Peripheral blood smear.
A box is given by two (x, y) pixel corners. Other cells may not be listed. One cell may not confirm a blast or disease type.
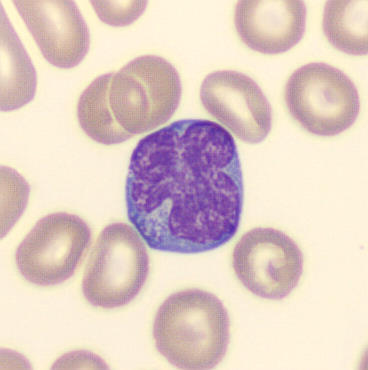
Hyperbasophilic/activated lymphocyte: (121, 116)-(250, 261)